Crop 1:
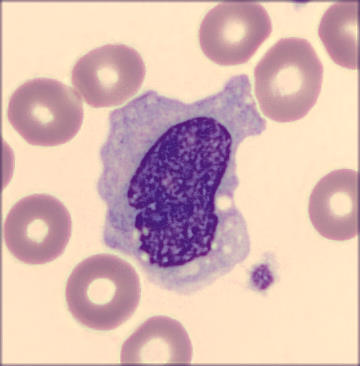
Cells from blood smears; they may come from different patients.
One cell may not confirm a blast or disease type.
Monocyte.
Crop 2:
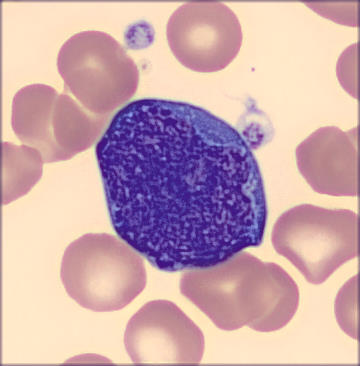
Undifferentiated blast.